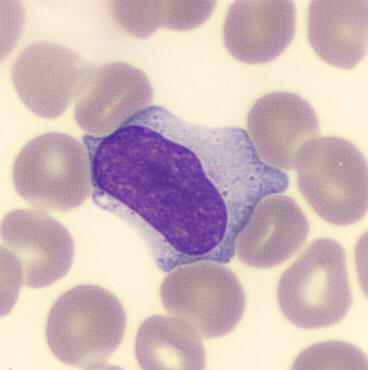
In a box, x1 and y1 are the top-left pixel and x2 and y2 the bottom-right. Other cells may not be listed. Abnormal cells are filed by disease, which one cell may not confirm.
Stained blood film.
Hyperbasophilic/activated lymphocyte: x1=85 y1=103 x2=269 y2=273